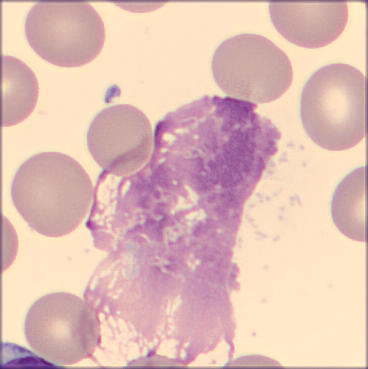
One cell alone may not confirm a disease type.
Peripheral blood smear.
Cell type: lysed cell.